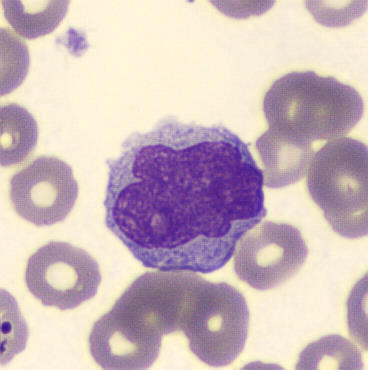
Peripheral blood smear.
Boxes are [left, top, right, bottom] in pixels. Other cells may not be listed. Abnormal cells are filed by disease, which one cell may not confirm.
Monoblast: [99, 116, 267, 276]